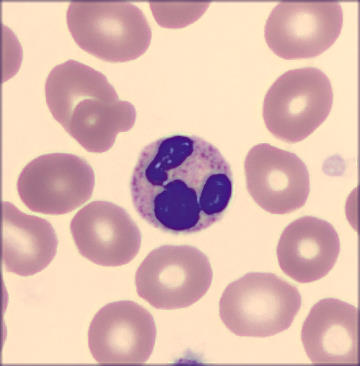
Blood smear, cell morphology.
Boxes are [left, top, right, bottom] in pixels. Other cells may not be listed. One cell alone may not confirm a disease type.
Neutrophil: [129, 131, 234, 234]